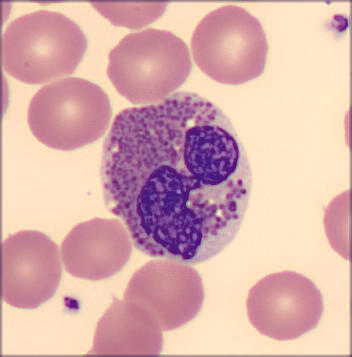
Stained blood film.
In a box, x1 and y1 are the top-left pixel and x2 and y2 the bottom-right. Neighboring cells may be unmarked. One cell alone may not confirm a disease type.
Eosinophil: x1=98 y1=89 x2=254 y2=264